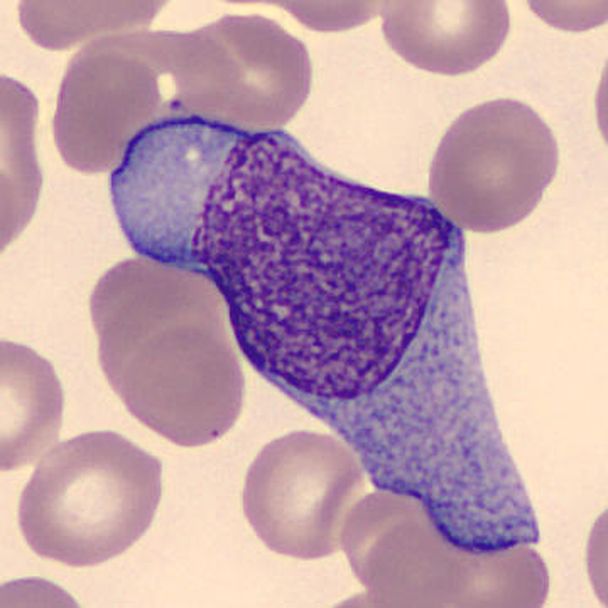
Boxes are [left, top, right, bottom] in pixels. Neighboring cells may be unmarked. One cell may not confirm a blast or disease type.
Microscope photo of a blood film.
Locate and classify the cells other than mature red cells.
Monoblast: [98, 117, 510, 501]